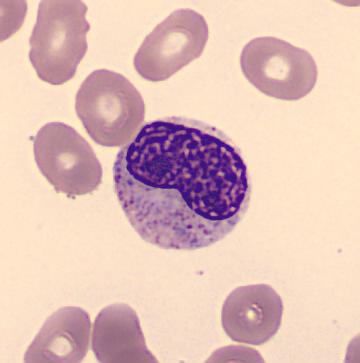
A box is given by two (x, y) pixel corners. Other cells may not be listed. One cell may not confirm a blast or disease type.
Peripheral blood smear.
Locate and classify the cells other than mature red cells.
Metamyelocyte: (110, 114)-(253, 254)